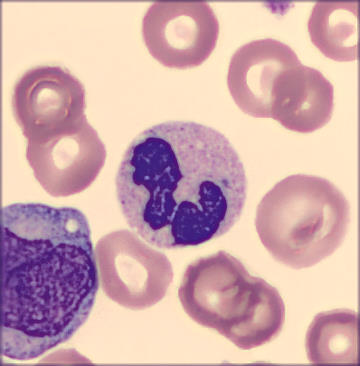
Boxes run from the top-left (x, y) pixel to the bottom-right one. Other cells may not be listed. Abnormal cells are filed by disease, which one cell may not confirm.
Blood smear, cell morphology.
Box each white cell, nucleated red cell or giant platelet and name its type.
Monocyte: (0, 203) to (101, 340)
Neutrophil: (113, 118) to (249, 250)